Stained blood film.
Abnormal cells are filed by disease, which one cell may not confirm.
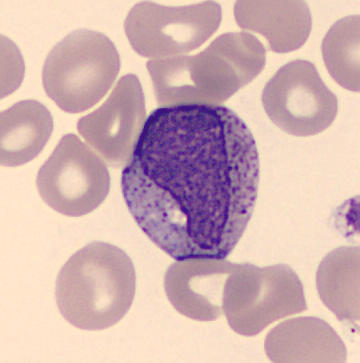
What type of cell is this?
This is a myelocyte.